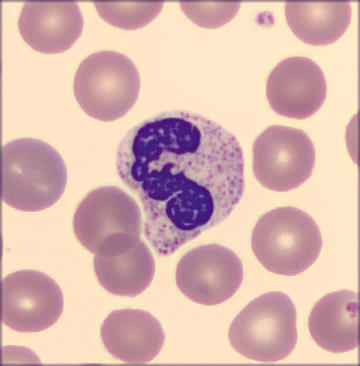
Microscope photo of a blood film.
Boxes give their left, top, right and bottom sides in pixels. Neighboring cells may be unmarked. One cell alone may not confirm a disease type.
Neutrophil: left=116, top=107, right=246, bottom=256